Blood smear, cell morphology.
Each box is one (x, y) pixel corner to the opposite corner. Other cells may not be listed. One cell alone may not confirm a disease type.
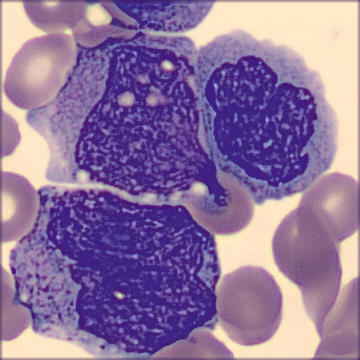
Acute promyelocytic leukemia (AML-M3) cell: (13, 184) to (221, 353)